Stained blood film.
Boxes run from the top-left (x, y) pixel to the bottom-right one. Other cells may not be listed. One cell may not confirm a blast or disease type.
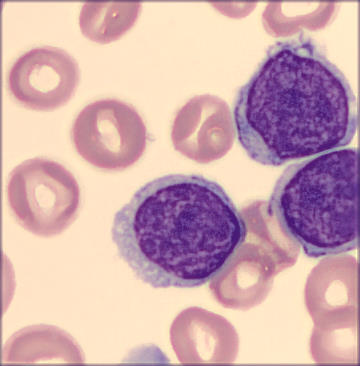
3 cells are marked: chronic lymphocytic leukemia cell (3).
Chronic lymphocytic leukemia cell: (110, 171) to (245, 291)
Chronic lymphocytic leukemia cell: (231, 39) to (356, 169)
Chronic lymphocytic leukemia cell: (270, 150) to (359, 256)